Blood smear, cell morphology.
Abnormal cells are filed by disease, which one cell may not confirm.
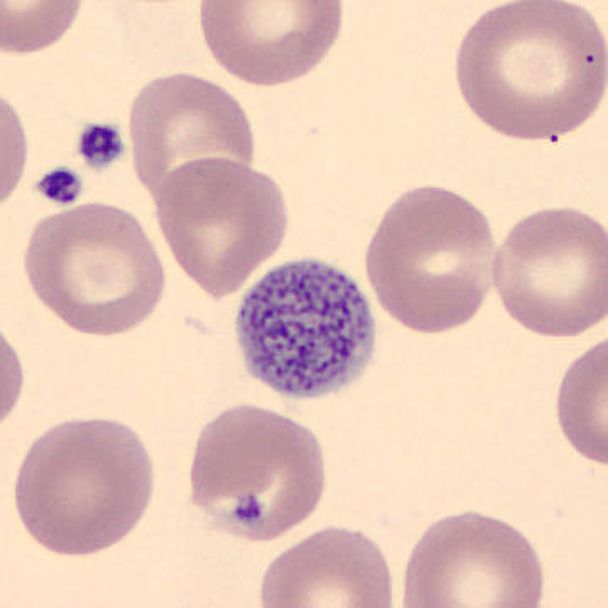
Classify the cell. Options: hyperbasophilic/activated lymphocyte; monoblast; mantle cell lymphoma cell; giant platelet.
This is a giant platelet.